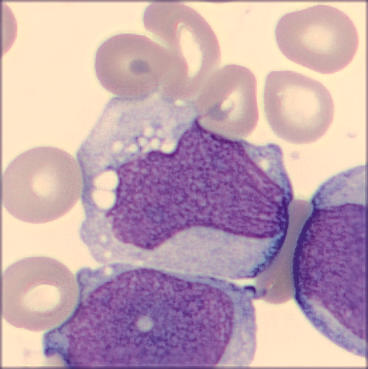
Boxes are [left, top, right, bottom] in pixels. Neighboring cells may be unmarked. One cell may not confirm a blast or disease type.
Blood smear, cell morphology.
Monoblast: [40, 271, 263, 365]
Monoblast: [74, 97, 299, 363]
Monoblast: [296, 145, 366, 343]
3 cells are marked: monoblast (3).